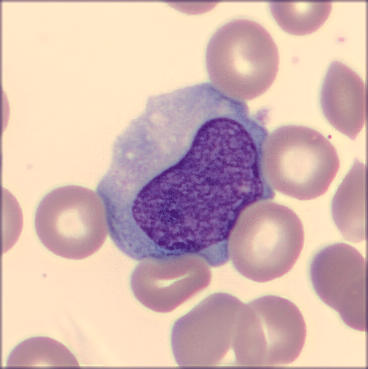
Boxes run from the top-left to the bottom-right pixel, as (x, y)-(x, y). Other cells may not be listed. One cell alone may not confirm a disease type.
Blood smear, cell morphology.
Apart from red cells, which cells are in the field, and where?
Hyperbasophilic/activated lymphocyte: (95, 82)-(274, 268)